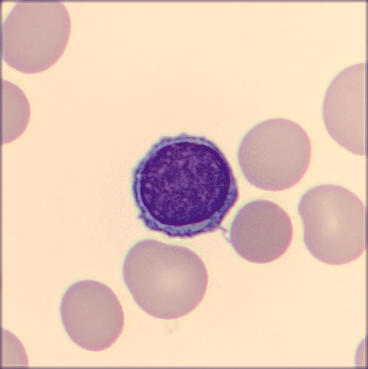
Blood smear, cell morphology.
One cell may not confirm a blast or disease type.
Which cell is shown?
Chronic lymphocytic leukemia cell.